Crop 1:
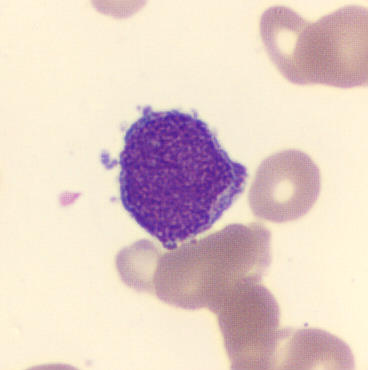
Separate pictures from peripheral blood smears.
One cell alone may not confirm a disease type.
Acute promyelocytic leukemia (AML-M3) cell.
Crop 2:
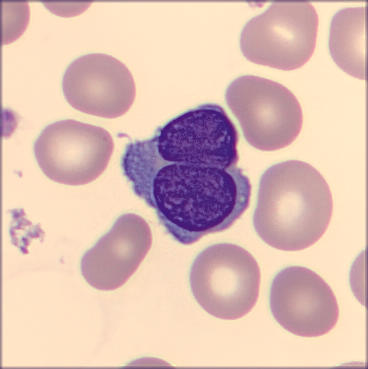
Sézary cell.
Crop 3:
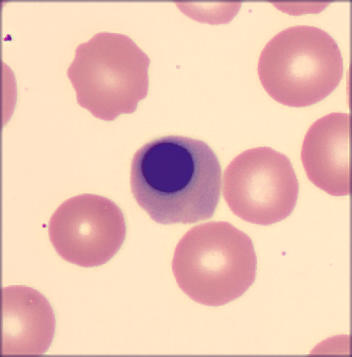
Erythroblast.
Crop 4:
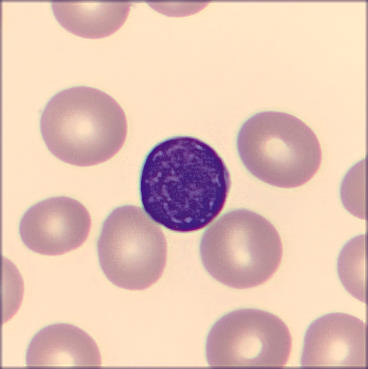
Lymphocyte.
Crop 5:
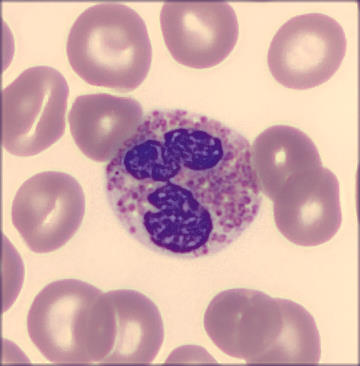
Eosinophil.
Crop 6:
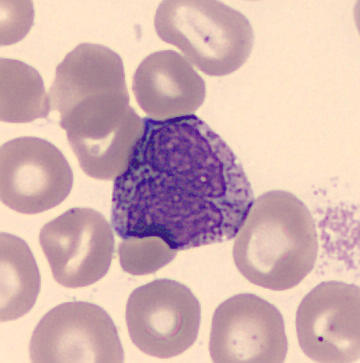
Metamyelocyte.
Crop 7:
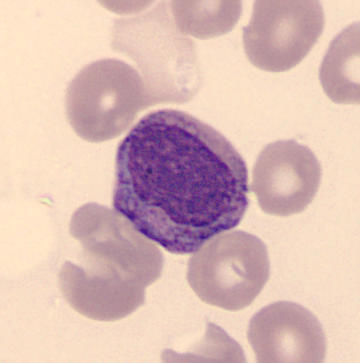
Myelocyte.
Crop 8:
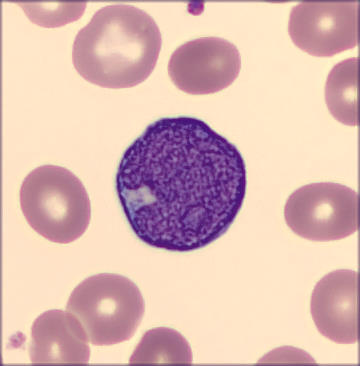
Lymphoblast.